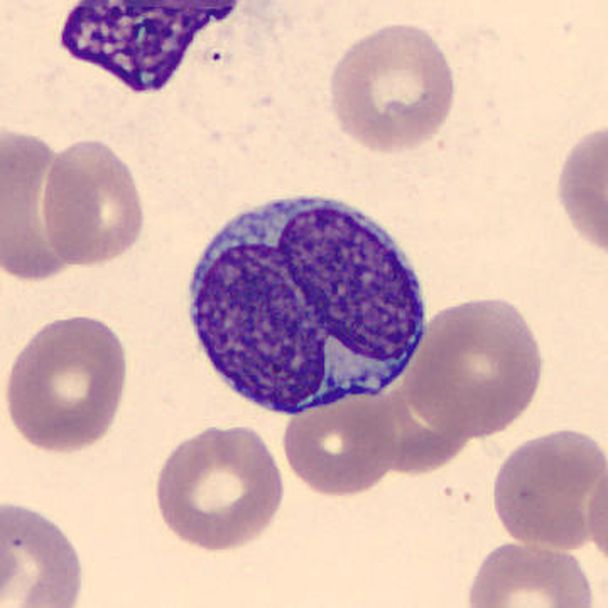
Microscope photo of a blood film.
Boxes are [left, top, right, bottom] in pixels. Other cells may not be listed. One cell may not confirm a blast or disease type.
Monoblast: [186, 193, 427, 416]